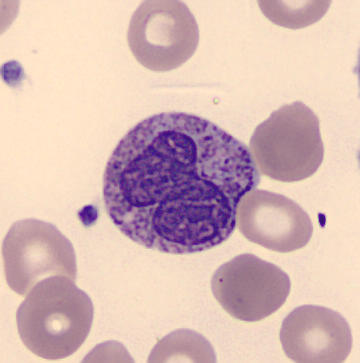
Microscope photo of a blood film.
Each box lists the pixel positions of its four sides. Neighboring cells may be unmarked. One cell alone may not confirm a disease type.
Metamyelocyte: left=98, top=109, right=256, bottom=257